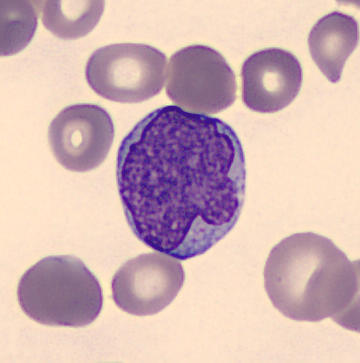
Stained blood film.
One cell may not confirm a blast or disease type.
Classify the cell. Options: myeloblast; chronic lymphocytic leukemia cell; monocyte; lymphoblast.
Lymphoblast.